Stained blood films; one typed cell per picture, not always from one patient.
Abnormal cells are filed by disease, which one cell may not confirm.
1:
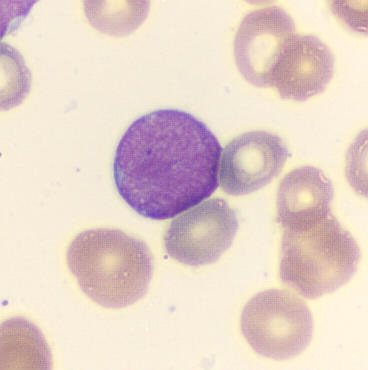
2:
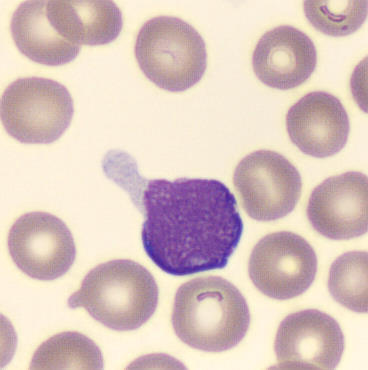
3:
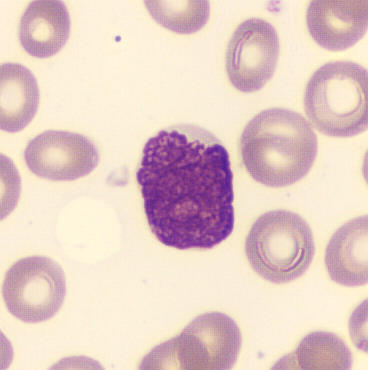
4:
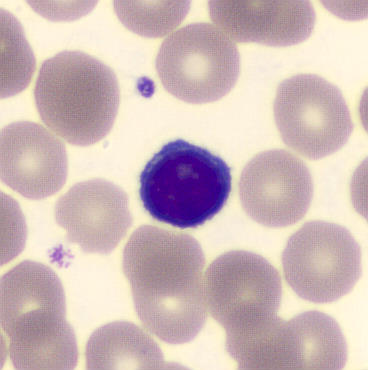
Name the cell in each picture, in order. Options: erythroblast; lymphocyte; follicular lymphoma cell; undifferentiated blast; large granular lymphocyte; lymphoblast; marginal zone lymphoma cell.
1: lymphoblast
2: lymphoblast
3: lymphoblast
4: lymphocyte